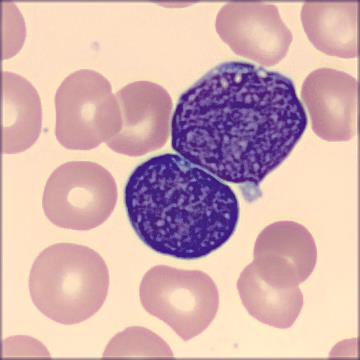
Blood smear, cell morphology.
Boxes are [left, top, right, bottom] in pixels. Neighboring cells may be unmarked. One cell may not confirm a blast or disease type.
Undifferentiated blast: [123, 151, 240, 260]
Undifferentiated blast: [170, 60, 307, 191]